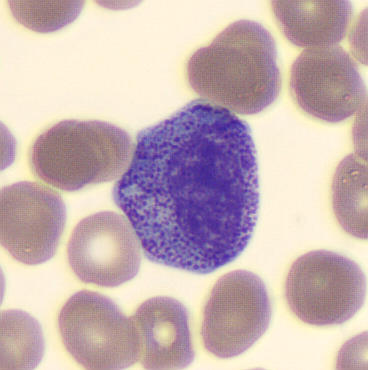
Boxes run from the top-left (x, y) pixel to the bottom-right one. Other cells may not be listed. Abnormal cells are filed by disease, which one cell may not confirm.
Blood smear, cell morphology.
(113, 100) to (265, 276): promyelocyte